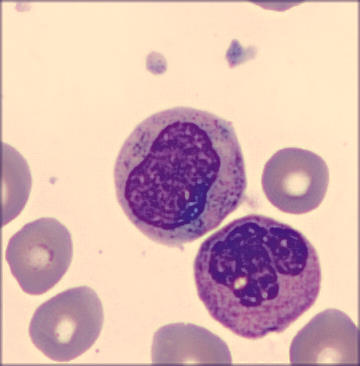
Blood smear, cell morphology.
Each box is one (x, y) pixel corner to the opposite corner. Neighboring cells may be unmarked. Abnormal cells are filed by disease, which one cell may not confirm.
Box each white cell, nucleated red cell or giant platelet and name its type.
Myelocyte: (111, 104) to (246, 247)
Neutrophil: (183, 209) to (323, 342)